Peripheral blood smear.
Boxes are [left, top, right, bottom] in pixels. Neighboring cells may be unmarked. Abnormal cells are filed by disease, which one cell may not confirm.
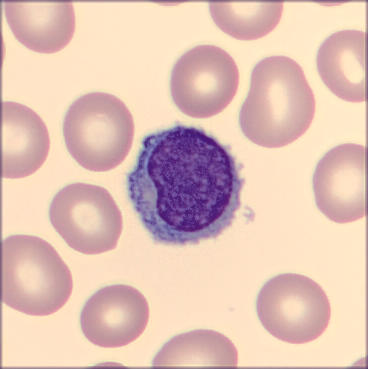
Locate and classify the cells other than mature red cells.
Lymphocyte: [126, 123, 244, 247]